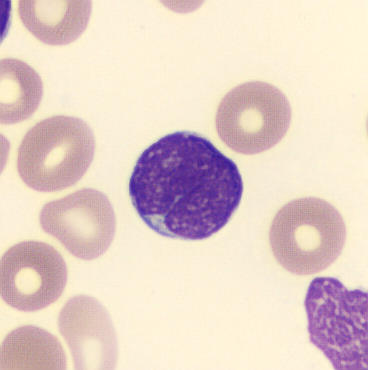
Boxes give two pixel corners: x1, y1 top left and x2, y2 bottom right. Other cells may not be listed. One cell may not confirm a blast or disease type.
Stained blood film.
x1=127 y1=128 x2=244 y2=242: mantle cell lymphoma cell
x1=284 y1=255 x2=368 y2=370: lysed cell